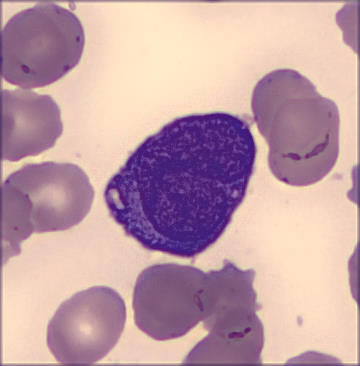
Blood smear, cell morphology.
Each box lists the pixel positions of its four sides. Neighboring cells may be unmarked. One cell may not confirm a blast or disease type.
Acute promyelocytic leukemia (AML-M3) cell: left=103, top=111, right=257, bottom=259